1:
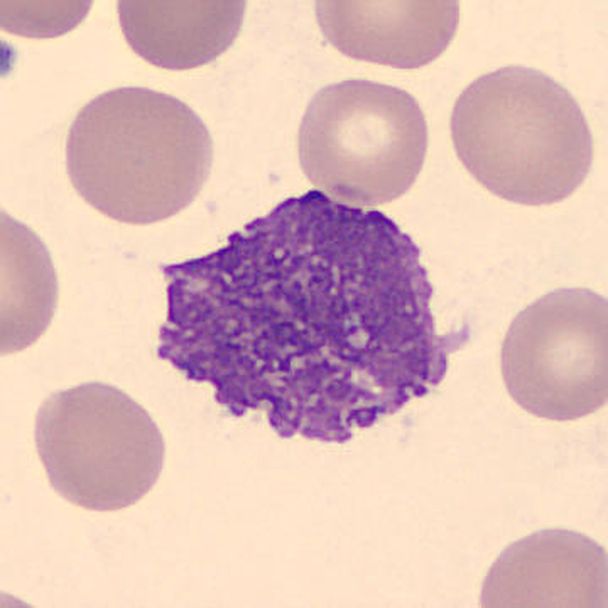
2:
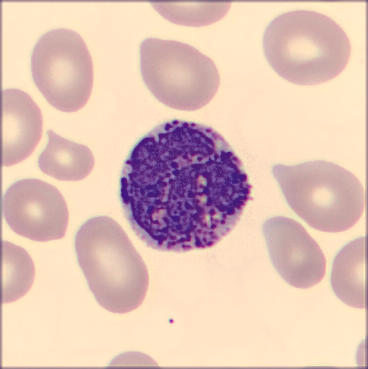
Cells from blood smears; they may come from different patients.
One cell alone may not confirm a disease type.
1: lysed cell
2: basophil